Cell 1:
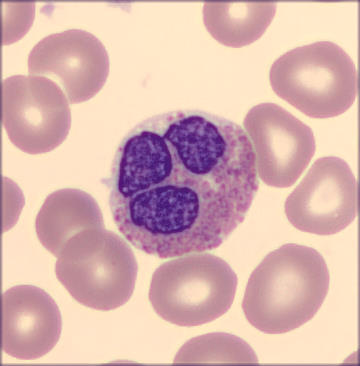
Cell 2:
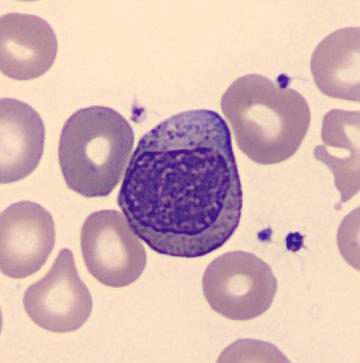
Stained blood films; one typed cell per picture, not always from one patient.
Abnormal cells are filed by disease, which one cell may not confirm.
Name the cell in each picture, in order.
Cell 1: eosinophil
Cell 2: myelocyte